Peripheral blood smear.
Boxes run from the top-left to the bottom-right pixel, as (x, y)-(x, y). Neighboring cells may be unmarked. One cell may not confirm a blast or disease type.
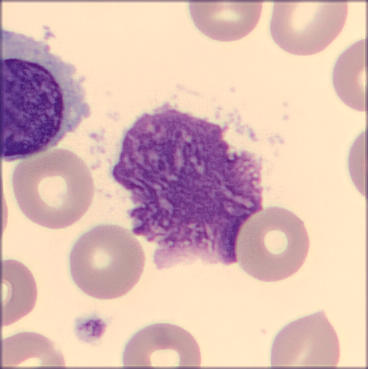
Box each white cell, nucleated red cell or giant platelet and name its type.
Chronic lymphocytic leukemia cell: (0, 24)-(78, 191)
Lysed cell: (112, 106)-(260, 267)